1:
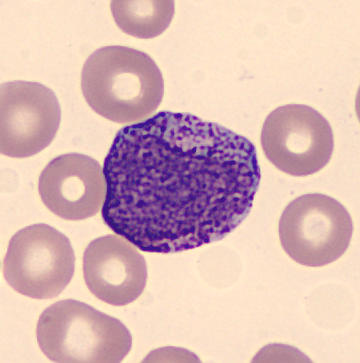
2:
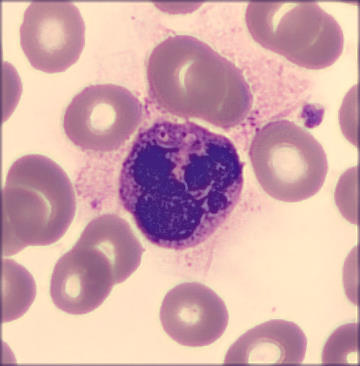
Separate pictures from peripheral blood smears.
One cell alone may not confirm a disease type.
1: promyelocyte
2: basophil